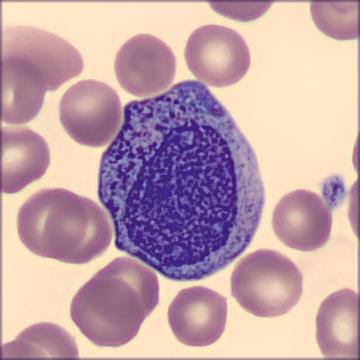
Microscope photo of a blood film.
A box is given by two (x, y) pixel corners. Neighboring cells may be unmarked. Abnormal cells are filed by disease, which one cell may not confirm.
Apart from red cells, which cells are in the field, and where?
Acute promyelocytic leukemia (AML-M3) cell: (97, 80)-(264, 283)